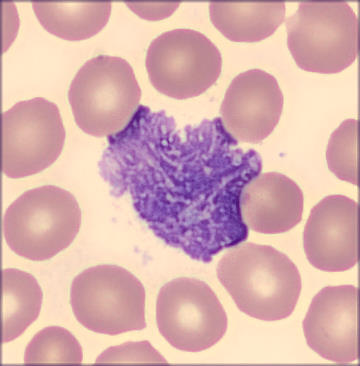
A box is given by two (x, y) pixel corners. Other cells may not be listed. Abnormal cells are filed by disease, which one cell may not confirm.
Stained blood film.
(96, 105)-(260, 265): lysed cell